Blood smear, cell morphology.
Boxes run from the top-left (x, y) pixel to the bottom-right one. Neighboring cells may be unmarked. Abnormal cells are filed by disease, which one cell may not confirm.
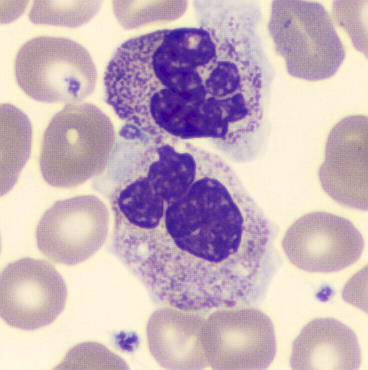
Neutrophil: (100, 3) to (278, 169)
Neutrophil: (106, 138) to (277, 313)